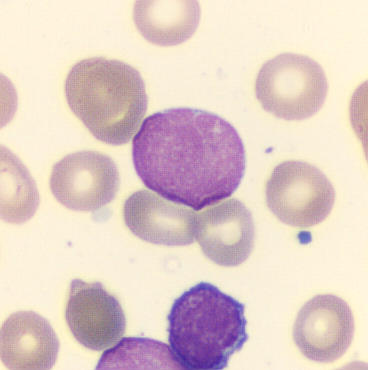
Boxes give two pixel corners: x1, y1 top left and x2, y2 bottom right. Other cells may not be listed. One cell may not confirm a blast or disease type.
Peripheral blood smear.
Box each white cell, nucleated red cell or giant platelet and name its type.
Lymphoblast: x1=132 y1=103 x2=245 y2=210
Lymphocyte: x1=164 y1=270 x2=232 y2=359